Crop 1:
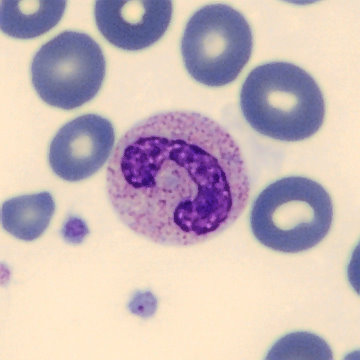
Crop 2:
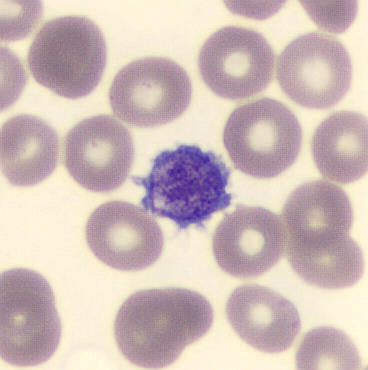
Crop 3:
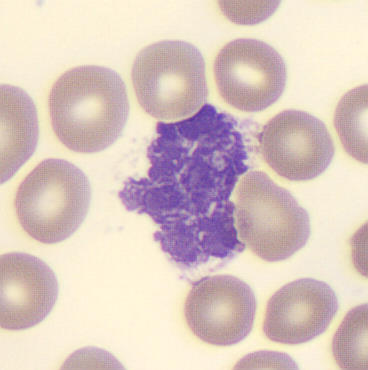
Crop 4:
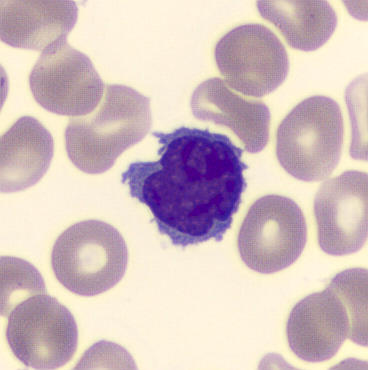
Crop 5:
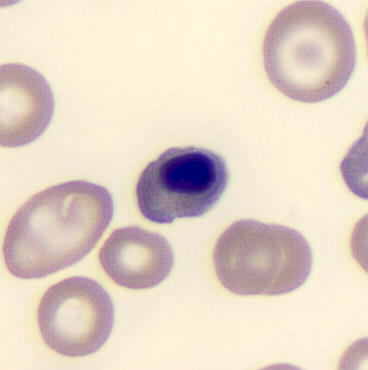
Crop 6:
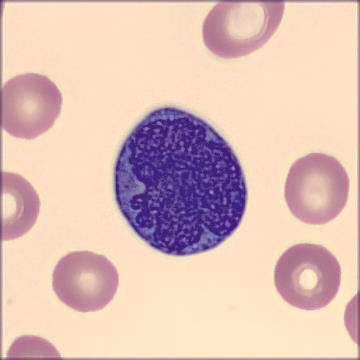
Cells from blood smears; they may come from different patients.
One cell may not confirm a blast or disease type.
Crop 1: neutrophil
Crop 2: giant platelet
Crop 3: lysed cell
Crop 4: lymphocyte
Crop 5: erythroblast
Crop 6: acute promyelocytic leukemia (AML-M3) cell